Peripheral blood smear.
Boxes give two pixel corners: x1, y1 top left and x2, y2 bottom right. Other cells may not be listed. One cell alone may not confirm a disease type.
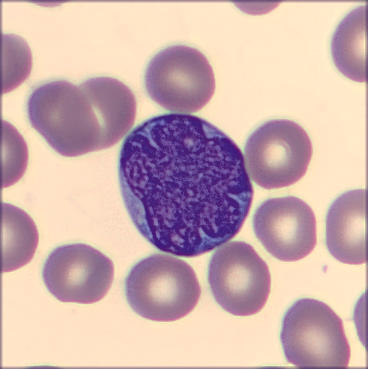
x1=115 y1=111 x2=254 y2=258: lymphoblast